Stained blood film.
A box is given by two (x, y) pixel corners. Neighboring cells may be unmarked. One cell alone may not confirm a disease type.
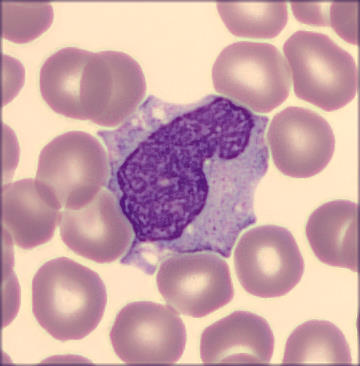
Monocyte: (98, 92)-(272, 266)